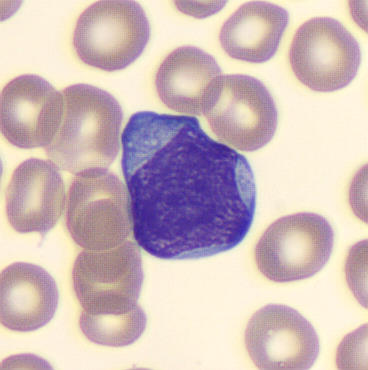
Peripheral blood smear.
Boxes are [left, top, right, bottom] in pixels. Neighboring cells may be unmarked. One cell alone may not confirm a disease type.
Mantle cell lymphoma cell: [116, 107, 262, 264]